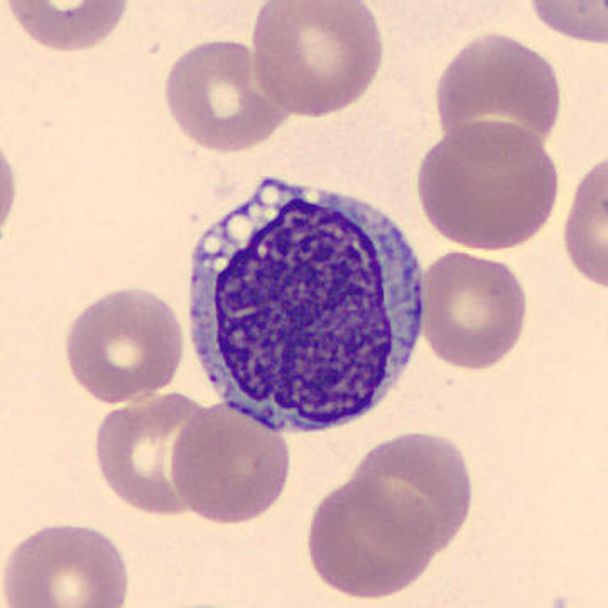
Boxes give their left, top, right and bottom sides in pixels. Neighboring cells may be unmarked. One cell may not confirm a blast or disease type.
Stained blood film.
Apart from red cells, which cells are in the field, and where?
Monoblast: left=188, top=178, right=427, bottom=435